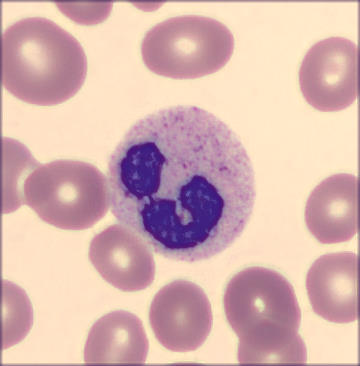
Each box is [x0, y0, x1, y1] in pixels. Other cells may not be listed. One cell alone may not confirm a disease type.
Peripheral blood smear.
Neutrophil: [106, 105, 256, 263]